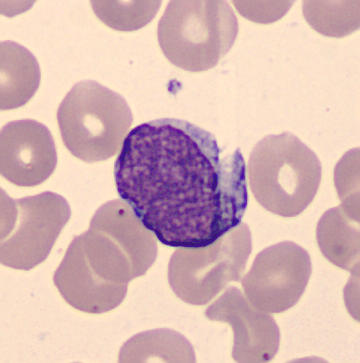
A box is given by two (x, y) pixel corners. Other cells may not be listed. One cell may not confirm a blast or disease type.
Blood smear, cell morphology.
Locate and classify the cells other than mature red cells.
Mantle cell lymphoma cell: (112, 116)-(245, 247)